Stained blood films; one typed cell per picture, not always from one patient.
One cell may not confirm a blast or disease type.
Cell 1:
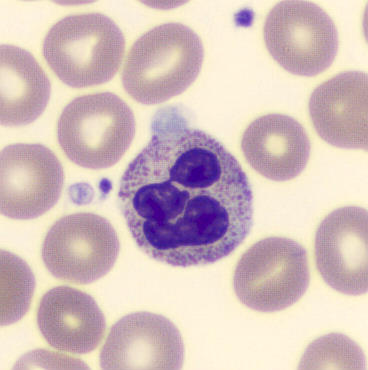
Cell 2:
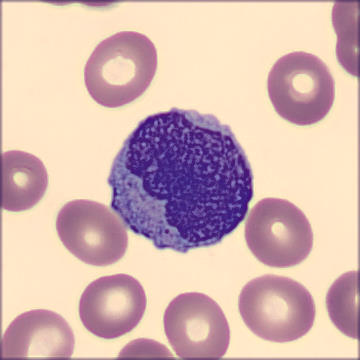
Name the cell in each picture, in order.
Cell 1: neutrophil
Cell 2: acute promyelocytic leukemia (AML-M3) cell